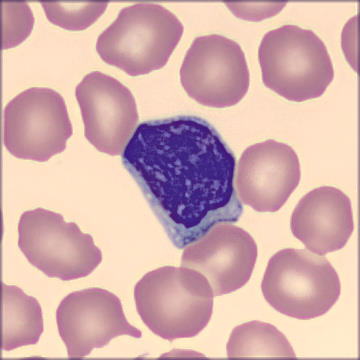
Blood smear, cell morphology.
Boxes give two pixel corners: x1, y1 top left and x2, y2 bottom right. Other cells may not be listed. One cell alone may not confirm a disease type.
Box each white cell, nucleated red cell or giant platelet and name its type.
Chronic lymphocytic leukemia cell: x1=121 y1=113 x2=243 y2=250